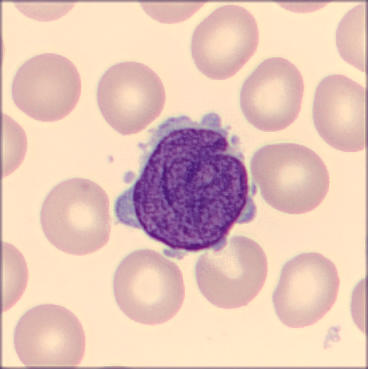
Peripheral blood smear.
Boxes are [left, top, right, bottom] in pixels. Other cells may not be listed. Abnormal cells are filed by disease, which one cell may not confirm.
[119, 110, 253, 256]: Sézary cell